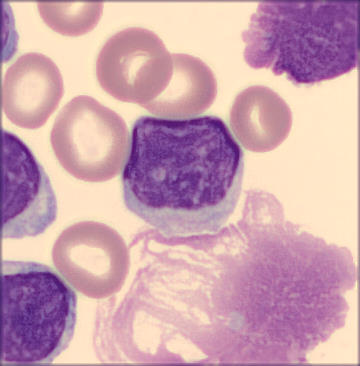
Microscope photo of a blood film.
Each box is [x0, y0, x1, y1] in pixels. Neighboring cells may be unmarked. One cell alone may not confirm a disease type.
[0, 0, 20, 72]: chronic lymphocytic leukemia cell
[120, 112, 244, 240]: chronic lymphocytic leukemia cell